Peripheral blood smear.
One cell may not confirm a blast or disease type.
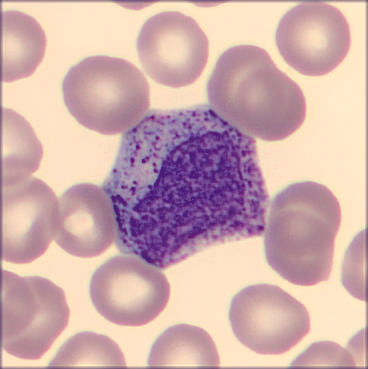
The cell is a myelocyte.